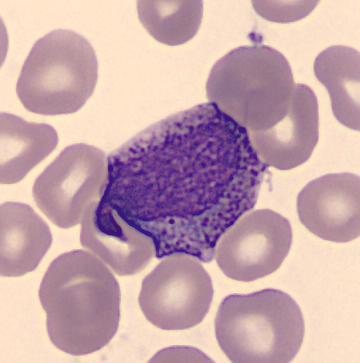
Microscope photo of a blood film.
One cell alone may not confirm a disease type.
The cell is a promyelocyte.